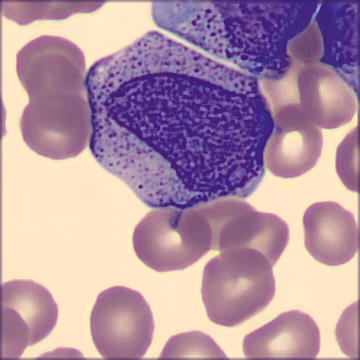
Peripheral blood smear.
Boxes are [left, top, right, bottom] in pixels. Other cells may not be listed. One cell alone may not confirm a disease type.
Acute promyelocytic leukemia (AML-M3) cell: [85, 24, 272, 212]